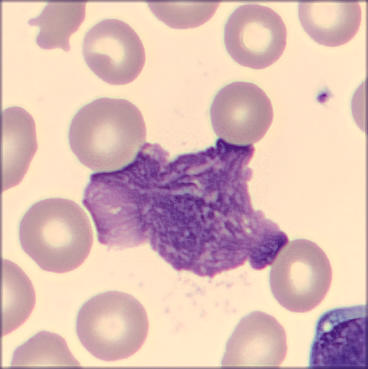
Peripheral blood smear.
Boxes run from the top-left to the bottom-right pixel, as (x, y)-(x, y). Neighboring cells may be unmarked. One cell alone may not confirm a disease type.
(88, 136)-(284, 279): lysed cell